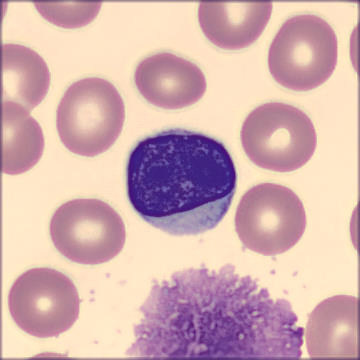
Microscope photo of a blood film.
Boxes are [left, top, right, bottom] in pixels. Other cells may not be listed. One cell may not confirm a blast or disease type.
[112, 265, 299, 360]: lysed cell
[124, 124, 238, 236]: chronic lymphocytic leukemia cell